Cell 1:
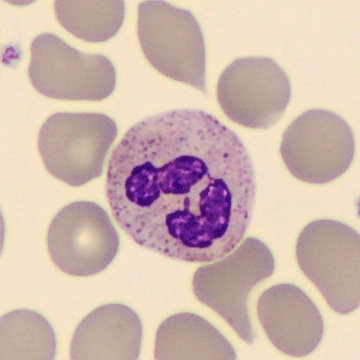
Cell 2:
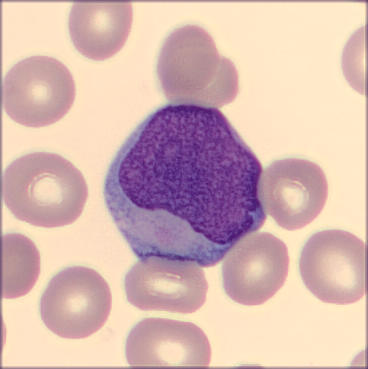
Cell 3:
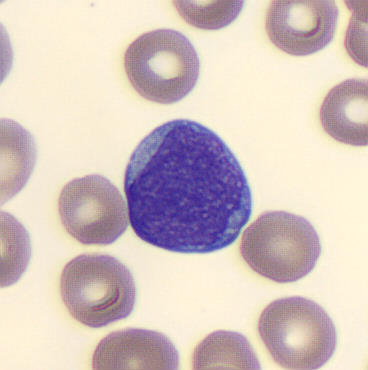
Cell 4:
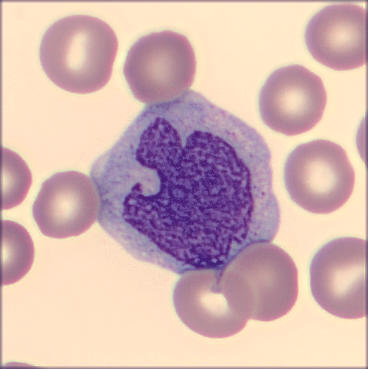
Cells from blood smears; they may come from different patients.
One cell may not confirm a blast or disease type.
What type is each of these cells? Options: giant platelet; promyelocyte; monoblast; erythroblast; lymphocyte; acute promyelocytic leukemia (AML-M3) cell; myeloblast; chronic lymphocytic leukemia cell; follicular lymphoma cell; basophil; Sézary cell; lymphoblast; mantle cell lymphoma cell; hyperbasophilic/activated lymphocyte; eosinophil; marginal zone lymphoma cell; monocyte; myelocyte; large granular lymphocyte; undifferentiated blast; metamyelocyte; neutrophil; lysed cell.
Cell 1: neutrophil
Cell 2: myeloblast
Cell 3: undifferentiated blast
Cell 4: monocyte